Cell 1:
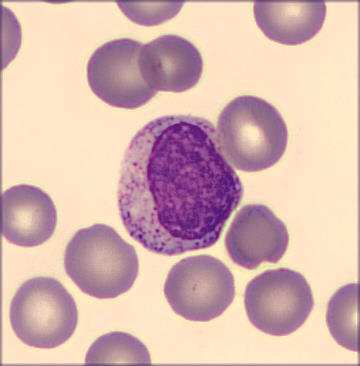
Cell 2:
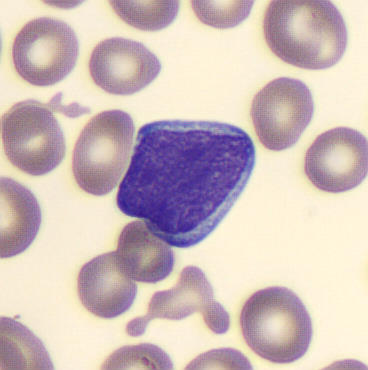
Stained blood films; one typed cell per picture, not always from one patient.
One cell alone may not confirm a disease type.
Cell 1: myelocyte
Cell 2: undifferentiated blast